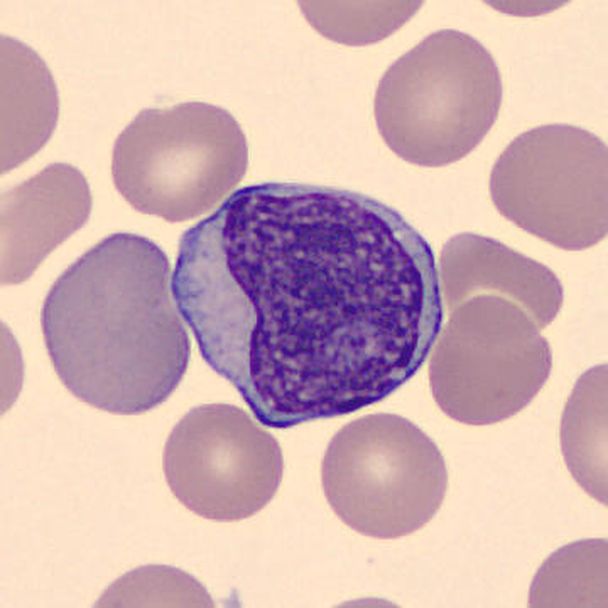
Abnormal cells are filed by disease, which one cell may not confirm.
Blood smear, cell morphology.
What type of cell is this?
Hyperbasophilic/activated lymphocyte.